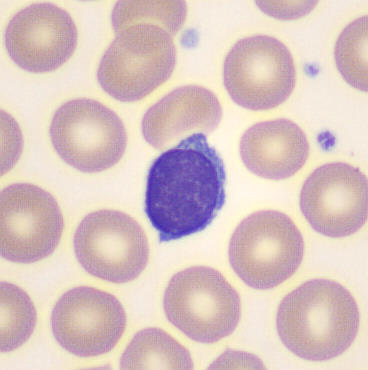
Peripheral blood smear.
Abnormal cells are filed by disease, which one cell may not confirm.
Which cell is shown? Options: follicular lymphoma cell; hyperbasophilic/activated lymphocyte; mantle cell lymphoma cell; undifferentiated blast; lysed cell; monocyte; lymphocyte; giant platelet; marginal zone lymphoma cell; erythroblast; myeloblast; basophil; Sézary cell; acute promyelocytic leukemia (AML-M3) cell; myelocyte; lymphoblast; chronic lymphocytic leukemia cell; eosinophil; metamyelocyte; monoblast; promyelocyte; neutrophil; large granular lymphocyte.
This is a chronic lymphocytic leukemia cell.